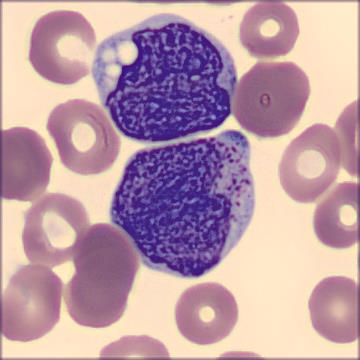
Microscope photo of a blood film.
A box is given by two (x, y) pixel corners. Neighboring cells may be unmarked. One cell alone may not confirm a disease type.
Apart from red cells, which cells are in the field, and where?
Acute promyelocytic leukemia (AML-M3) cell: (94, 11)-(238, 144)
Acute promyelocytic leukemia (AML-M3) cell: (110, 131)-(256, 279)